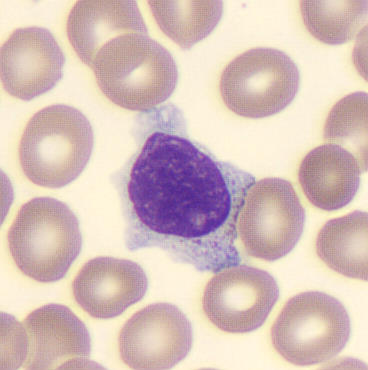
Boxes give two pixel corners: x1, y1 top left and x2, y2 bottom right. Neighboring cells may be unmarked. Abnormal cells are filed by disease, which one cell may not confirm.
Stained blood film.
x1=115 y1=102 x2=253 y2=274: large granular lymphocyte